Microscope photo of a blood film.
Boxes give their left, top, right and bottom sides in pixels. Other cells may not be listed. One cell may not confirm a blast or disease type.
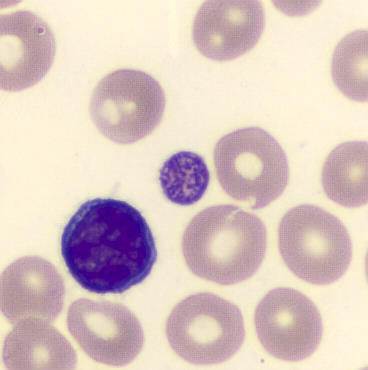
left=146, top=130, right=247, bottom=232: giant platelet